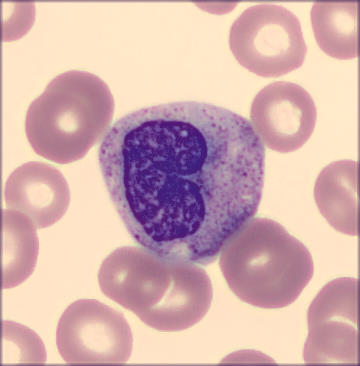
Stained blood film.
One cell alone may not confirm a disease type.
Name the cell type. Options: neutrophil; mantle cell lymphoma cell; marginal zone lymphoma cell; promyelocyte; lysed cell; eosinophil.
This is a neutrophil.